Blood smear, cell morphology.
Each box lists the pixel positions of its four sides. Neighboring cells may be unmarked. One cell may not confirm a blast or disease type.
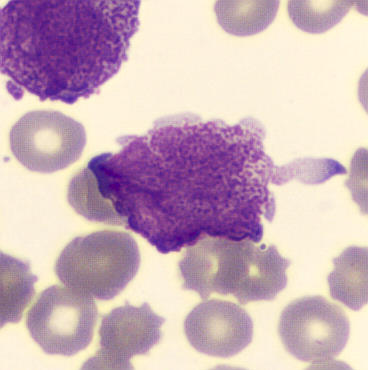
Acute promyelocytic leukemia (AML-M3) cell: left=92, top=108, right=276, bottom=254